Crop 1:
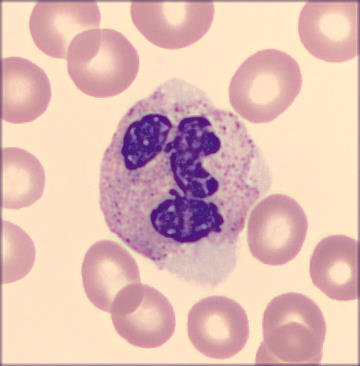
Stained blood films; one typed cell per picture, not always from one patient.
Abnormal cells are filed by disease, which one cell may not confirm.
Neutrophil.
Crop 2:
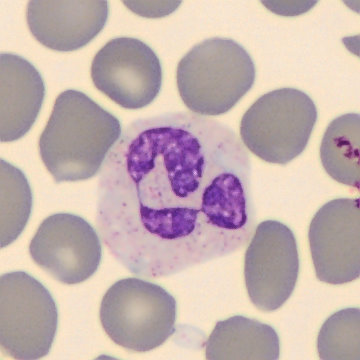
Neutrophil.
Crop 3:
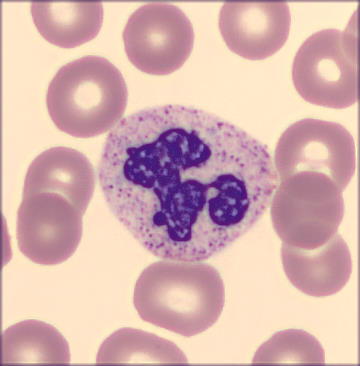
Neutrophil.